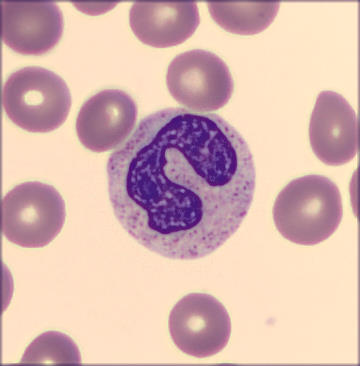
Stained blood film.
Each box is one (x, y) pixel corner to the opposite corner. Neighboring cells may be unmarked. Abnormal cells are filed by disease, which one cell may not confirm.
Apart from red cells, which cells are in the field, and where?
Neutrophil: (105, 107) to (257, 261)